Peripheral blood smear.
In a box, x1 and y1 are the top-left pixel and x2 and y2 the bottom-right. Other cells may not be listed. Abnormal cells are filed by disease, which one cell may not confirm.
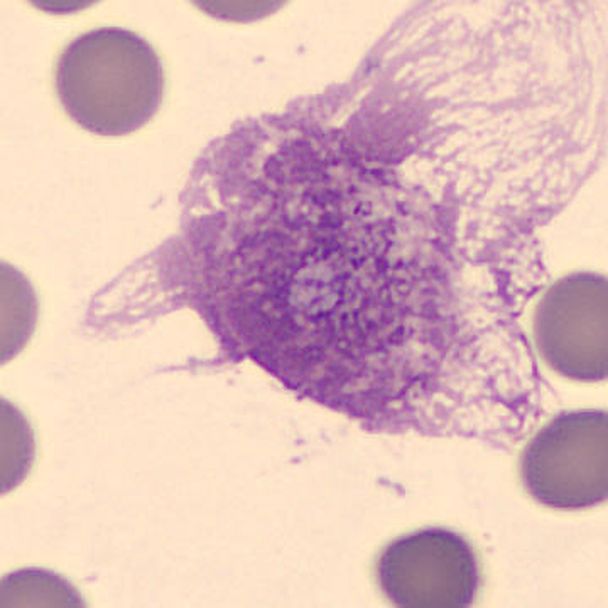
Lysed cell: x1=157 y1=12 x2=600 y2=449